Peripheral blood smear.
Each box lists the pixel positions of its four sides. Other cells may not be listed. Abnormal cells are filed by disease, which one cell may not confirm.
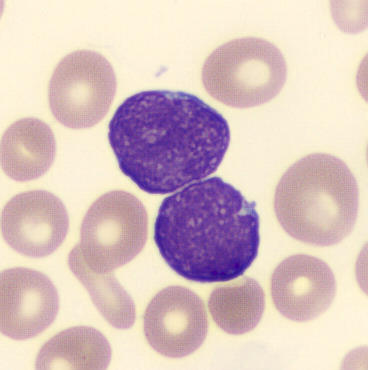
Mantle cell lymphoma cell: left=107, top=86, right=230, bottom=195
Mantle cell lymphoma cell: left=153, top=174, right=262, bottom=284